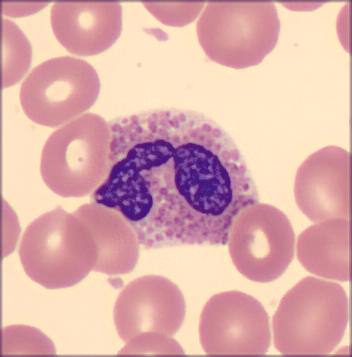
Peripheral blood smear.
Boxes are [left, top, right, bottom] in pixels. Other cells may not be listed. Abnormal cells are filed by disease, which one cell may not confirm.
Eosinophil: [93, 103, 256, 250]